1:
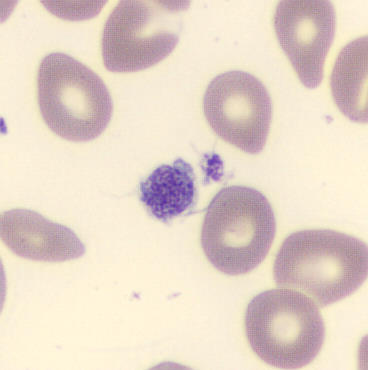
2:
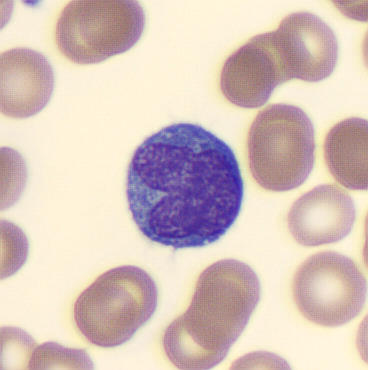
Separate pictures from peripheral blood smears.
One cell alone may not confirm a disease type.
1: giant platelet
2: hyperbasophilic/activated lymphocyte